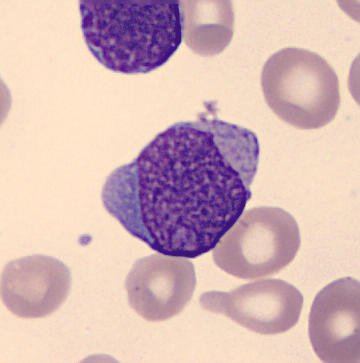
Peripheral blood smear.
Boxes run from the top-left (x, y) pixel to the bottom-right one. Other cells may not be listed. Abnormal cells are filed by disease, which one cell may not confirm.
Lymphoblast: (100, 114) to (260, 259)